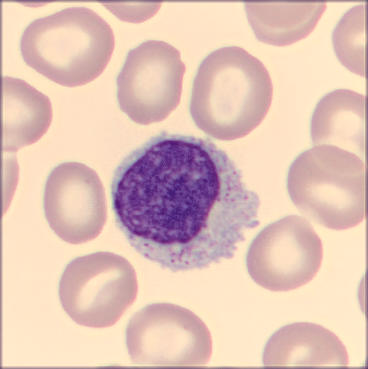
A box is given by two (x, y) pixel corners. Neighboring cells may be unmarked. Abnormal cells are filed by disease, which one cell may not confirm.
Peripheral blood smear.
Large granular lymphocyte: (107, 131)-(258, 274)